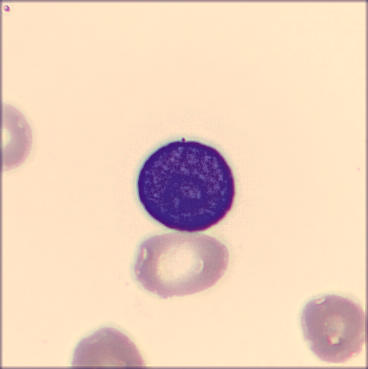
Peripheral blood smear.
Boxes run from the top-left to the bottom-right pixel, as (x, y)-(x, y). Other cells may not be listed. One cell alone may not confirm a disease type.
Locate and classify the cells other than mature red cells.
Lymphoblast: (134, 134)-(236, 233)